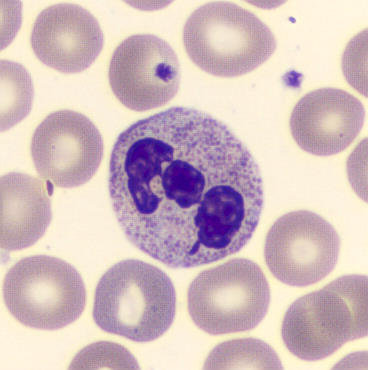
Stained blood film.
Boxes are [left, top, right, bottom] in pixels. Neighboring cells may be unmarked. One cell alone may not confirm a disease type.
[104, 105, 266, 271]: neutrophil